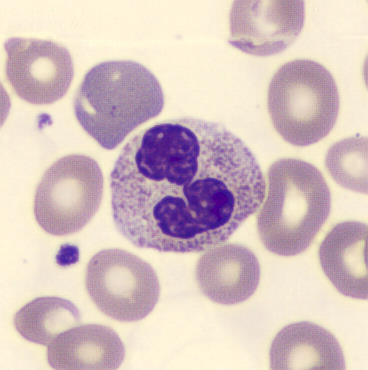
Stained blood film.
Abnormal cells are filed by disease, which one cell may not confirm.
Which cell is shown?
This is a neutrophil.